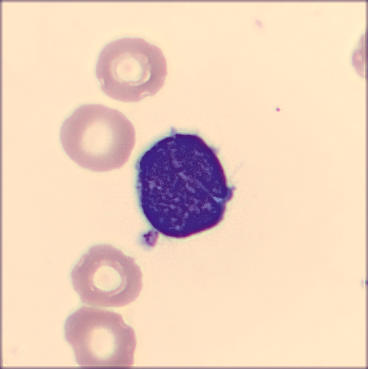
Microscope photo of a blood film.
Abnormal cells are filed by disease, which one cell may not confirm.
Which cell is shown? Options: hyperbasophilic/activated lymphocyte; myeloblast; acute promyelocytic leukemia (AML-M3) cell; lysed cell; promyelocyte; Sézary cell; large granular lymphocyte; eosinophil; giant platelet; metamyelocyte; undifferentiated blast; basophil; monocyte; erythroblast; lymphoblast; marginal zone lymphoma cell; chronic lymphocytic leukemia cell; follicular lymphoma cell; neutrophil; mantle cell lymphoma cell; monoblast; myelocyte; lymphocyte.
The cell is a lymphoblast.